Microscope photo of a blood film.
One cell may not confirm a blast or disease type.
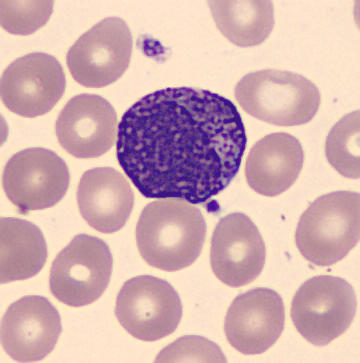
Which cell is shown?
This is a myelocyte.